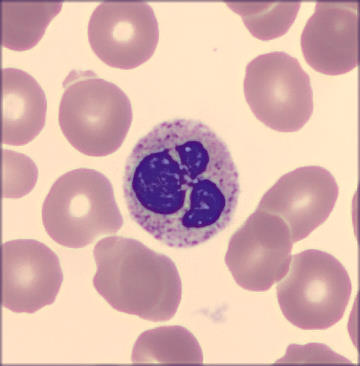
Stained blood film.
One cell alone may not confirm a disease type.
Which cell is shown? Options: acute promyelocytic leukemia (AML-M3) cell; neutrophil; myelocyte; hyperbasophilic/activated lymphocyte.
This is a neutrophil.